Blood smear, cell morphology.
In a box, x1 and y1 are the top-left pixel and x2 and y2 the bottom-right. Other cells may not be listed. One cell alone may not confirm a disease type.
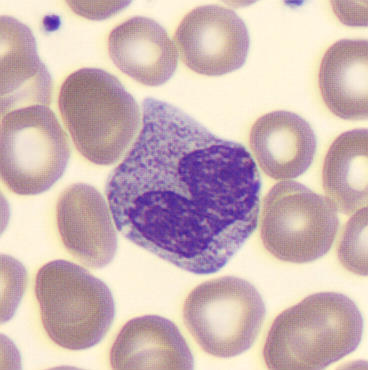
Metamyelocyte: x1=100 y1=99 x2=265 y2=277